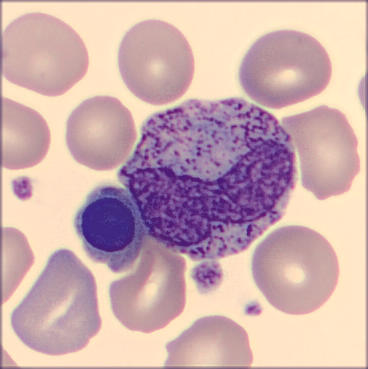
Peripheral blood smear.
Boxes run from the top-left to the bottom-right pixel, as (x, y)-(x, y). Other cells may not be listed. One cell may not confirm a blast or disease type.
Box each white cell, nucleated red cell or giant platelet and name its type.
Erythroblast: (72, 184)-(147, 269)
Metamyelocyte: (129, 92)-(286, 256)